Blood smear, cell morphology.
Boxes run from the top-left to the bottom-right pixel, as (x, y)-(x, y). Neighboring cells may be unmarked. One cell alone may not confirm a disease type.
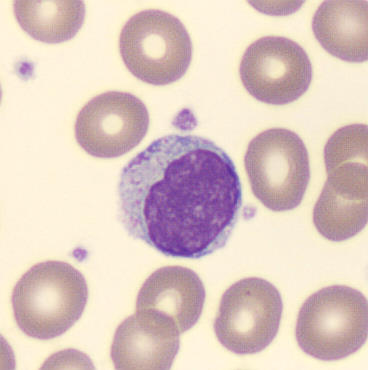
(116, 132)-(243, 261): large granular lymphocyte